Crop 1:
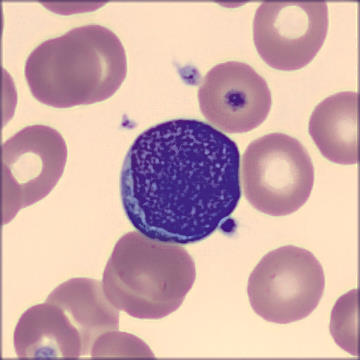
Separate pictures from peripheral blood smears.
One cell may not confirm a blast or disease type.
Myeloblast.
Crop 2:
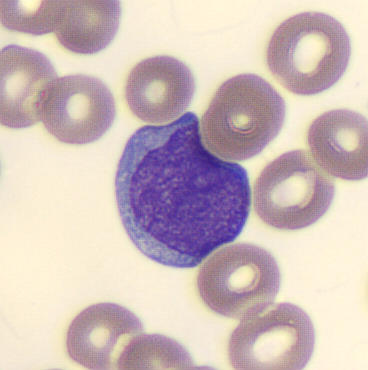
Myeloblast.
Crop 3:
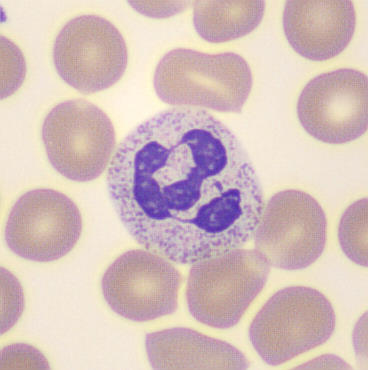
Neutrophil.
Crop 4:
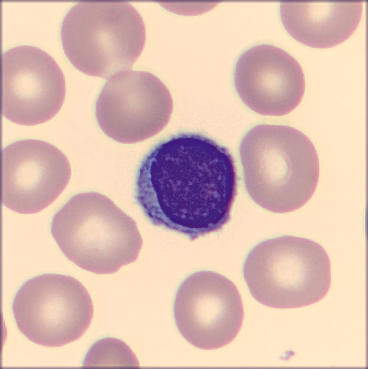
Lymphocyte.